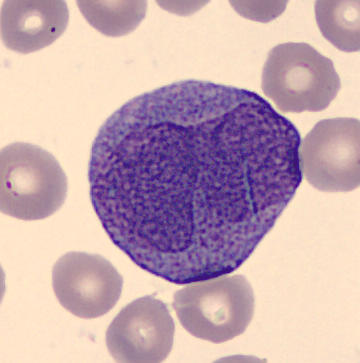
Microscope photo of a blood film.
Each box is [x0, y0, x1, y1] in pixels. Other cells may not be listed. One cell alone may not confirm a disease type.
Acute promyelocytic leukemia (AML-M3) cell: [86, 76, 299, 285]